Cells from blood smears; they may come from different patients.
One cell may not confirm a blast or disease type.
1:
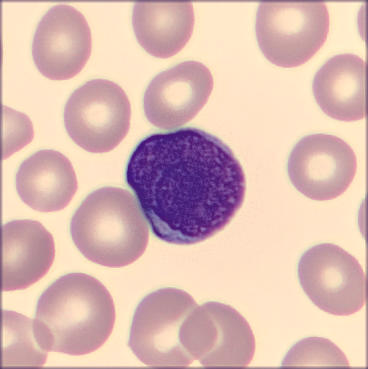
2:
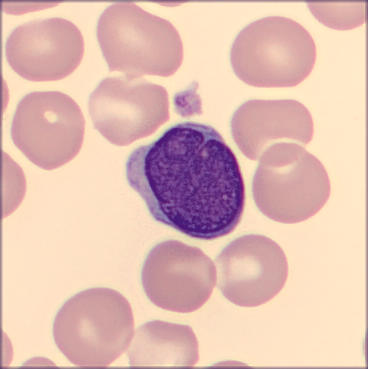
1: lymphoblast
2: Sézary cell